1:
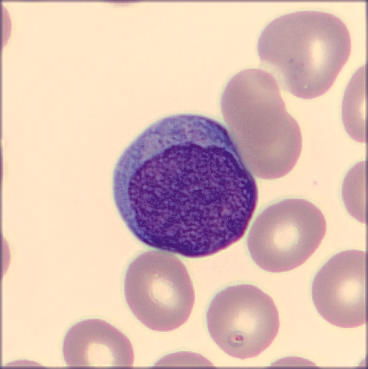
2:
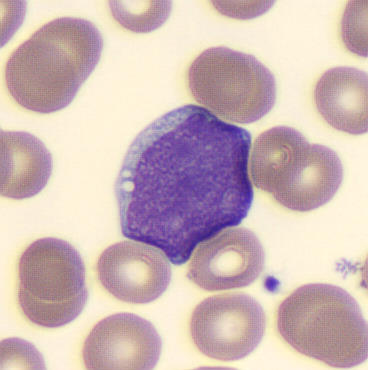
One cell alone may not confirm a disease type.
Cells from blood smears; they may come from different patients.
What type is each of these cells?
1: undifferentiated blast
2: myeloblast